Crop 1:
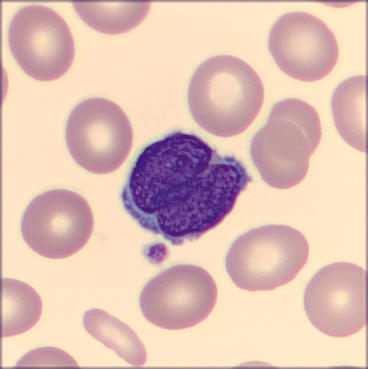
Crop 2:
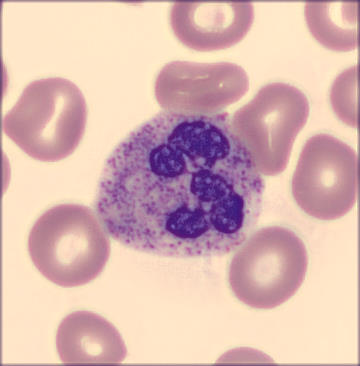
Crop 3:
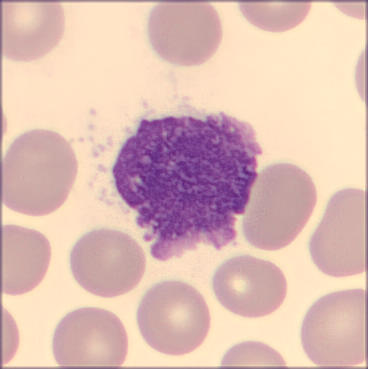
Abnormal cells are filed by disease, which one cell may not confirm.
Cells from blood smears; they may come from different patients.
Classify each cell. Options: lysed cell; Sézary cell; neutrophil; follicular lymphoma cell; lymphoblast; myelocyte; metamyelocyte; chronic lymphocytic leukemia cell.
Crop 1: Sézary cell
Crop 2: neutrophil
Crop 3: lysed cell